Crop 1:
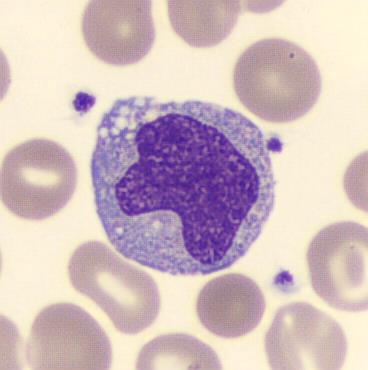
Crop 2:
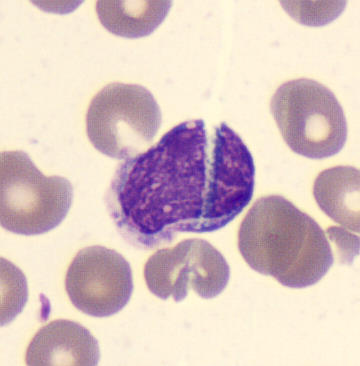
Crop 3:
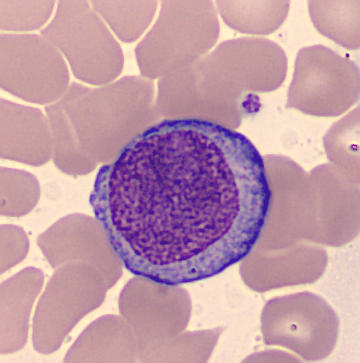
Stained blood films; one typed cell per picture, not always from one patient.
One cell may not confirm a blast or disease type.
Crop 1: monocyte
Crop 2: mantle cell lymphoma cell
Crop 3: monoblast